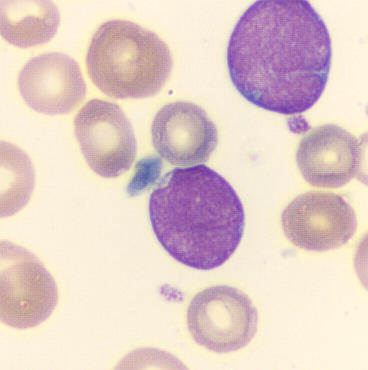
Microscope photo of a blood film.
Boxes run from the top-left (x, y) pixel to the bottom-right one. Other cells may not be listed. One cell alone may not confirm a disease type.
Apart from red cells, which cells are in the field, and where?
Lymphoblast: (148, 163) to (245, 270)
Lymphoblast: (225, 0) to (335, 115)